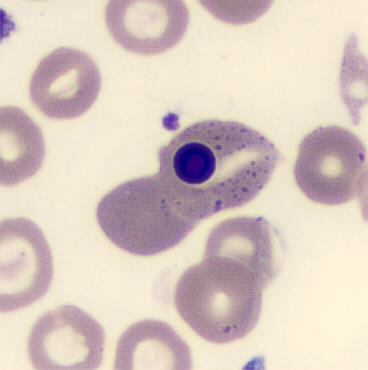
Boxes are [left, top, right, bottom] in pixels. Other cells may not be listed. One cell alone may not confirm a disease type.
Stained blood film.
Erythroblast: [158, 116, 278, 220]